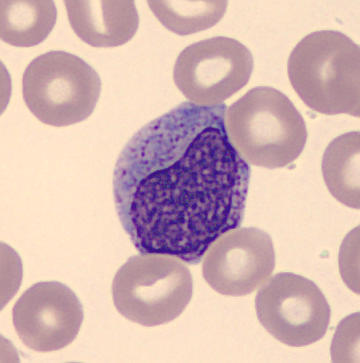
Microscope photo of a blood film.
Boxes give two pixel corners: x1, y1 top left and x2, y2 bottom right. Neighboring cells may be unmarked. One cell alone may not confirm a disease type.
Myelocyte: x1=111 y1=101 x2=251 y2=264